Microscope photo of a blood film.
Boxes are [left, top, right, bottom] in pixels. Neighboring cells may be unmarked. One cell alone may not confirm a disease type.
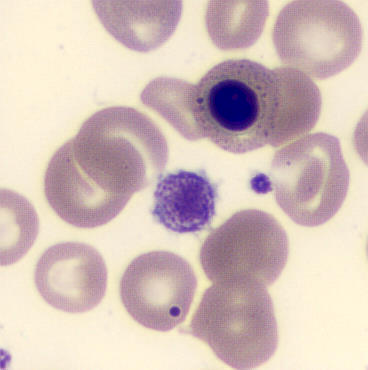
[135, 151, 235, 248]: giant platelet